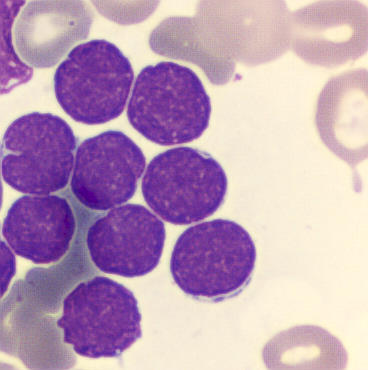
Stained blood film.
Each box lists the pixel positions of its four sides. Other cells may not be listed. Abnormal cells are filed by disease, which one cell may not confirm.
7 cells are marked: follicular lymphoma cell (7).
left=0, top=195, right=84, bottom=262: follicular lymphoma cell
left=2, top=111, right=77, bottom=195: follicular lymphoma cell
left=59, top=275, right=144, bottom=359: follicular lymphoma cell
left=84, top=203, right=167, bottom=277: follicular lymphoma cell
left=126, top=59, right=214, bottom=146: follicular lymphoma cell
left=139, top=144, right=230, bottom=224: follicular lymphoma cell
left=167, top=217, right=258, bottom=303: follicular lymphoma cell